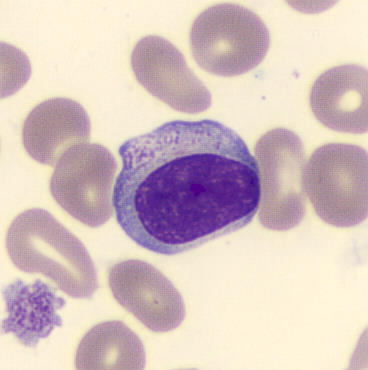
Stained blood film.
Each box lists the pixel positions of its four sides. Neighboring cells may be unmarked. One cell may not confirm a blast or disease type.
left=111, top=117, right=263, bottom=259: large granular lymphocyte